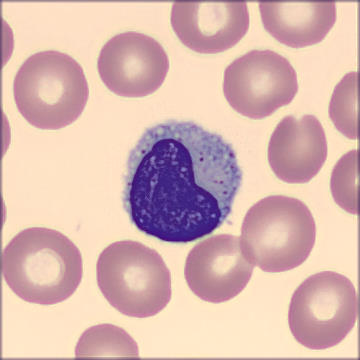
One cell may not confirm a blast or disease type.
Microscope photo of a blood film.
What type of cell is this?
Large granular lymphocyte.